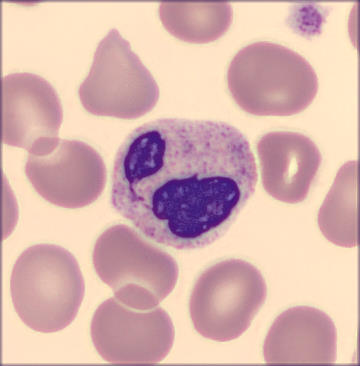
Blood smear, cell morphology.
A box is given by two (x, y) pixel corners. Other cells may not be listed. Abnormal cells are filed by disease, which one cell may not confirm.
(109, 115)-(257, 253): neutrophil